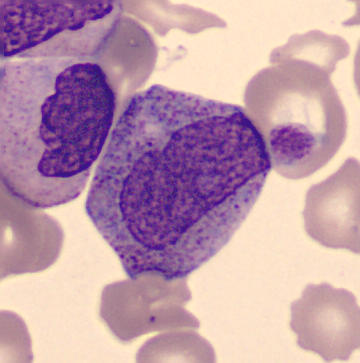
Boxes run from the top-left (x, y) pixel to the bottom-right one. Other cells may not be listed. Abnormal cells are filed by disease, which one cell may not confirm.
Blood smear, cell morphology.
(84, 82) to (268, 286): promyelocyte